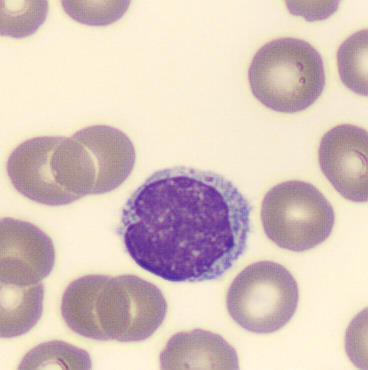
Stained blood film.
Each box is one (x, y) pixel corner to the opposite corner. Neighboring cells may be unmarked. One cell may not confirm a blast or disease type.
(117, 162) to (254, 287): large granular lymphocyte